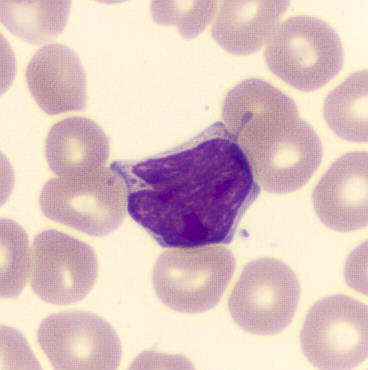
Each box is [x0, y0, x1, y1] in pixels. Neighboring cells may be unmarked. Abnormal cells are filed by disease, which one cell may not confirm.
Microscope photo of a blood film.
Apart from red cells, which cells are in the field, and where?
Follicular lymphoma cell: [123, 119, 261, 251]